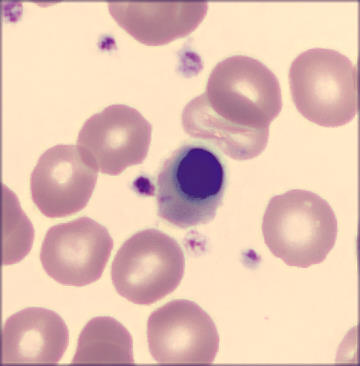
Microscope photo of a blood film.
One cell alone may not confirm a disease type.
This is an erythroblast.